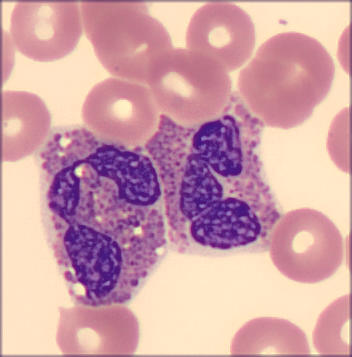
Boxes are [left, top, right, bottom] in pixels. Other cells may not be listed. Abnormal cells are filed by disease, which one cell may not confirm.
Peripheral blood smear.
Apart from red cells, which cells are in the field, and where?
Eosinophil: [36, 121, 168, 311]
Eosinophil: [152, 90, 280, 260]